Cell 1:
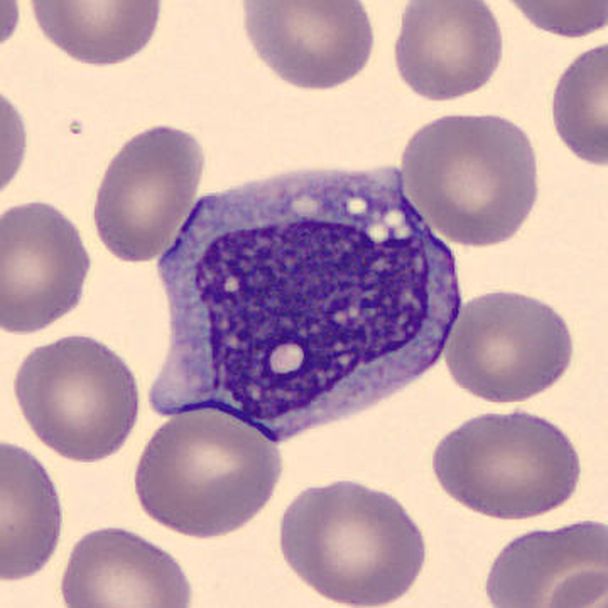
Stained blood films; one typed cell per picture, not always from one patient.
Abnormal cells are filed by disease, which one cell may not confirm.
Monocyte.
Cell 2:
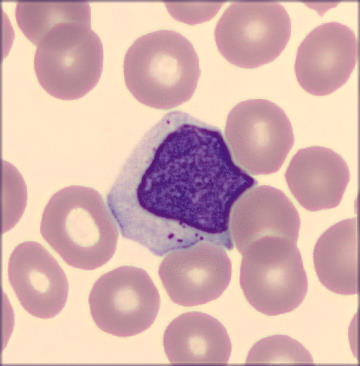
Large granular lymphocyte.
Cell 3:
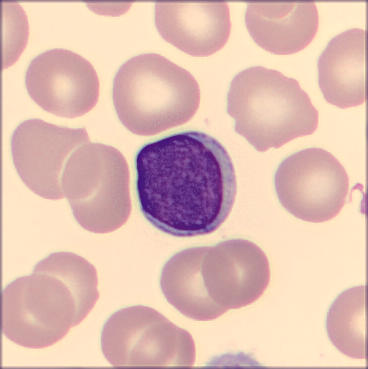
Lymphocyte.